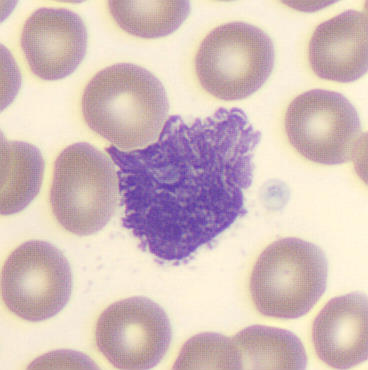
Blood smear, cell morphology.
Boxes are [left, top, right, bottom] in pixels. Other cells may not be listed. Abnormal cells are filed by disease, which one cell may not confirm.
Lysed cell: [106, 106, 262, 268]